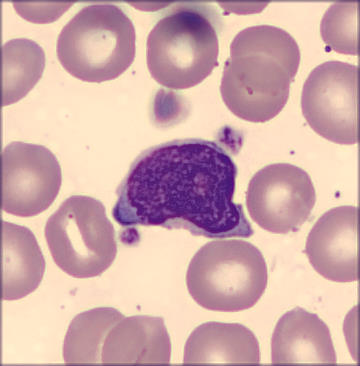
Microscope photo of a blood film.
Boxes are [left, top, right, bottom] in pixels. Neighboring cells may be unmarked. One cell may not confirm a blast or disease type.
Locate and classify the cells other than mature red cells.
Sézary cell: [113, 134, 250, 238]